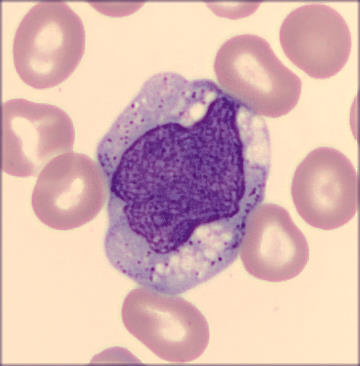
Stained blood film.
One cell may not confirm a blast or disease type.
This is a monocyte.